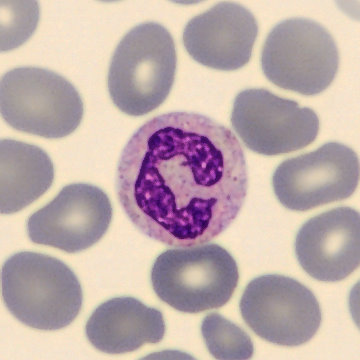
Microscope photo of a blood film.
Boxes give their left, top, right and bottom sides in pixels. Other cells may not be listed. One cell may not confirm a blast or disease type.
left=113, top=107, right=250, bottom=250: neutrophil